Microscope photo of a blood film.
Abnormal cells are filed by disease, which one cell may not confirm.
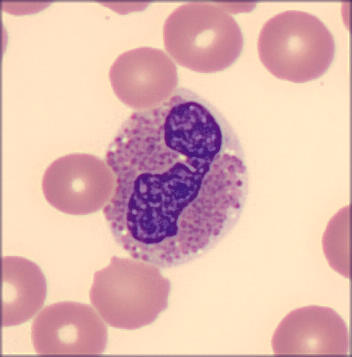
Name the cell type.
Eosinophil.